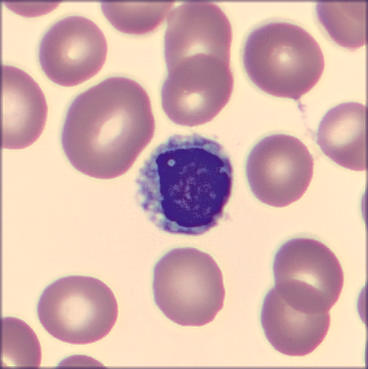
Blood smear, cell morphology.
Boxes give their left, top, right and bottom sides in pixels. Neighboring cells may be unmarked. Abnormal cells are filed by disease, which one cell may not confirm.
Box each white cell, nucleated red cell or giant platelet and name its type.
Lymphocyte: left=134, top=132, right=234, bottom=236